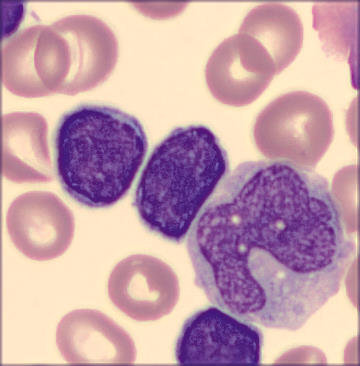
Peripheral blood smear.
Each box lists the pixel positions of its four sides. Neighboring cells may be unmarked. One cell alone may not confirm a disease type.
left=0, top=1, right=33, bottom=50: chronic lymphocytic leukemia cell
left=52, top=102, right=147, bottom=207: chronic lymphocytic leukemia cell
left=133, top=124, right=228, bottom=242: chronic lymphocytic leukemia cell
3 cells are marked: chronic lymphocytic leukemia cell (3).